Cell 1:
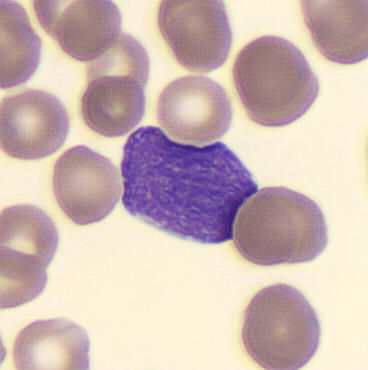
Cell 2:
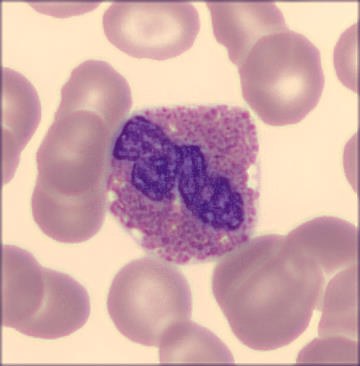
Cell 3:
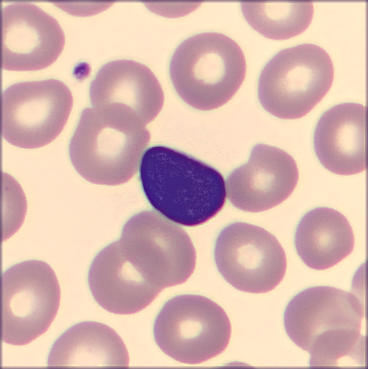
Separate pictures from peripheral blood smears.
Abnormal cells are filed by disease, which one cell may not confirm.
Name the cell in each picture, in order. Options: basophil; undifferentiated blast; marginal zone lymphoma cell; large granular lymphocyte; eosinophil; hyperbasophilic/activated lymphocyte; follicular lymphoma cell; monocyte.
Cell 1: undifferentiated blast
Cell 2: eosinophil
Cell 3: follicular lymphoma cell